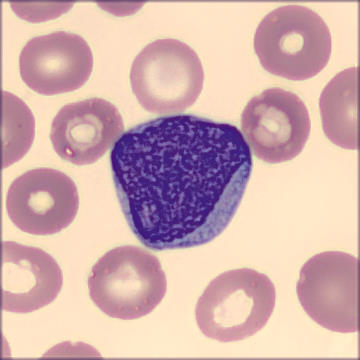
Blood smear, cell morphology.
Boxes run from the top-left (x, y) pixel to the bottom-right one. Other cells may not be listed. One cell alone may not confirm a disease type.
Undifferentiated blast: (109, 111) to (254, 253)